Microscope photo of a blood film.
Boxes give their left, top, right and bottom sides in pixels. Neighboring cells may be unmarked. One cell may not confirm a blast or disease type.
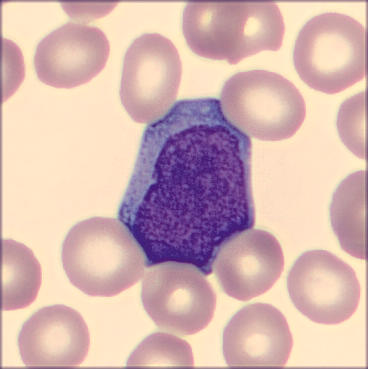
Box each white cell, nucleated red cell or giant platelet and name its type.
Myeloblast: left=115, top=99, right=257, bottom=276